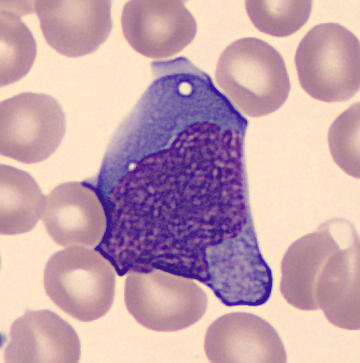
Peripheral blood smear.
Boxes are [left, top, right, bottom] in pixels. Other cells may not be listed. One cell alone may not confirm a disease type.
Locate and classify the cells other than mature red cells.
Hyperbasophilic/activated lymphocyte: [91, 49, 261, 290]